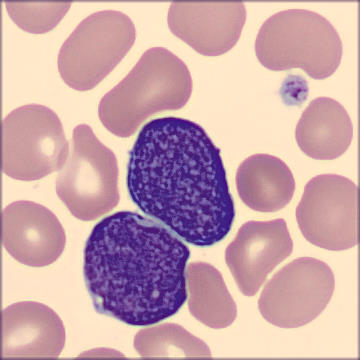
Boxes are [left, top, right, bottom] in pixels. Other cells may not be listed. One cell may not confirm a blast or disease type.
Microscope photo of a blood film.
Undifferentiated blast: [81, 209, 190, 325]
Undifferentiated blast: [125, 114, 236, 246]